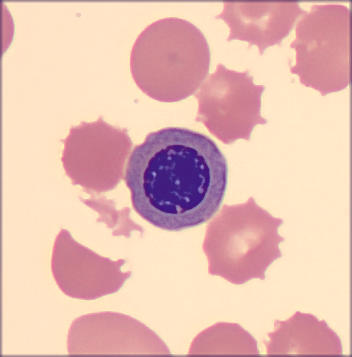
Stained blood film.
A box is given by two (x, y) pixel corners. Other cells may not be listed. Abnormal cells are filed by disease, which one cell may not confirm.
Erythroblast: (126, 124)-(229, 232)